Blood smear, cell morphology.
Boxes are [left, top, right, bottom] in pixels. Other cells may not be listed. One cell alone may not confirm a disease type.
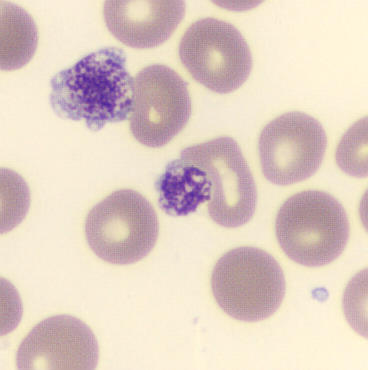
Giant platelet: [48, 46, 133, 130]